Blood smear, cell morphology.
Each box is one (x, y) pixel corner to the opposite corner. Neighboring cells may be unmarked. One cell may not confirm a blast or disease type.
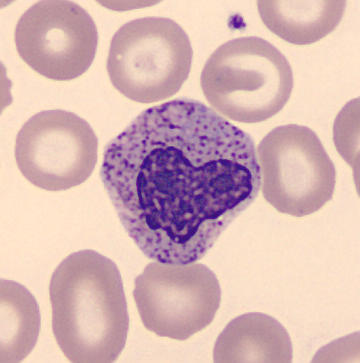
Metamyelocyte: (99, 98) to (261, 266)